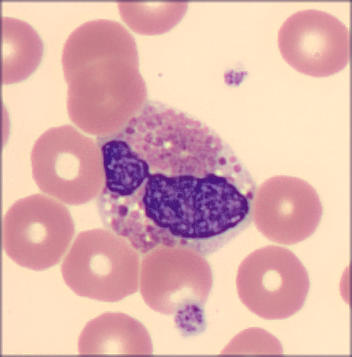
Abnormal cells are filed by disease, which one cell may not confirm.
Microscope photo of a blood film.
Eosinophil.